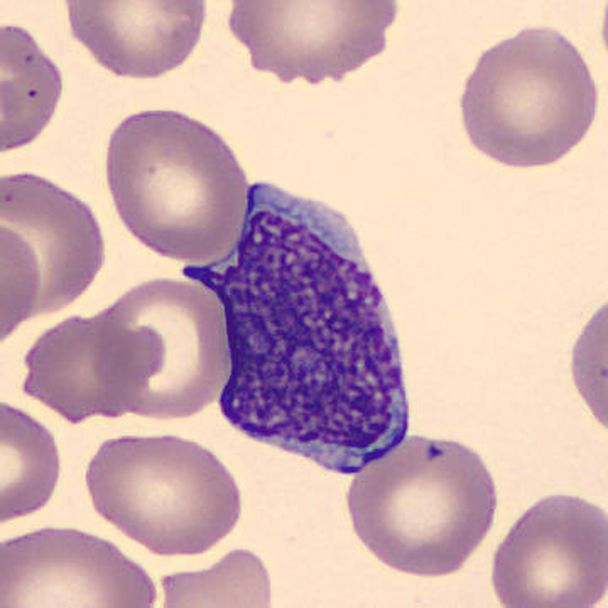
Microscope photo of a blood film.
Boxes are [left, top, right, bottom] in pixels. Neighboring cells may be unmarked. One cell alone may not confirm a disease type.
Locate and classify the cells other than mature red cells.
Myeloblast: [191, 177, 411, 475]